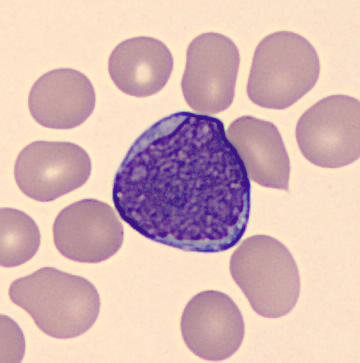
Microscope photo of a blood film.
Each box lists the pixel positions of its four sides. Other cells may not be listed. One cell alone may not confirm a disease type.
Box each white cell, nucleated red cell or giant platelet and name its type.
Lymphoblast: left=110, top=109, right=252, bottom=255